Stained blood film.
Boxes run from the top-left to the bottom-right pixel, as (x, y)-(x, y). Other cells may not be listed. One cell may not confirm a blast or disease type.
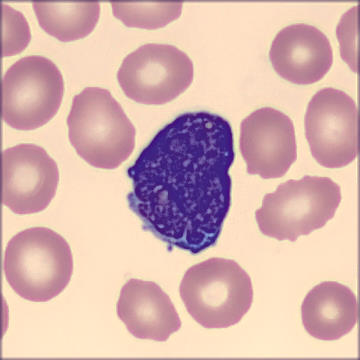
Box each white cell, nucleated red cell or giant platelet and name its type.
Undifferentiated blast: (125, 109)-(236, 255)